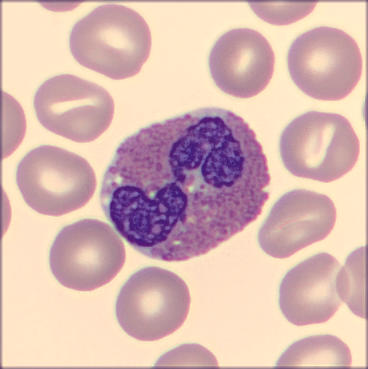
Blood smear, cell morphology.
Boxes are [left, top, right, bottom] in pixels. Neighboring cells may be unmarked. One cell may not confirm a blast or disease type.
Eosinophil: [99, 104, 271, 262]